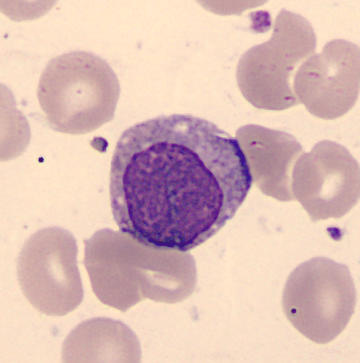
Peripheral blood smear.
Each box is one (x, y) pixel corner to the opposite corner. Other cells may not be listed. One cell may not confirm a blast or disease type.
Myelocyte: (107, 113) to (251, 255)